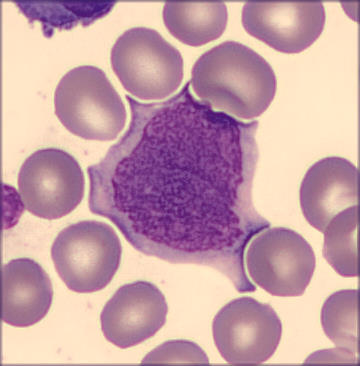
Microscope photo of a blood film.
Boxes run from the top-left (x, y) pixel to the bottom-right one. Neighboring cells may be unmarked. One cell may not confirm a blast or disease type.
(90, 85) to (261, 277): acute promyelocytic leukemia (AML-M3) cell